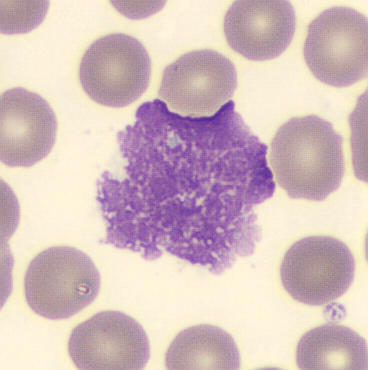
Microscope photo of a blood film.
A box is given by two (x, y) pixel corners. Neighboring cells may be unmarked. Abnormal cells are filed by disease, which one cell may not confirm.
(91, 97)-(276, 276): lysed cell